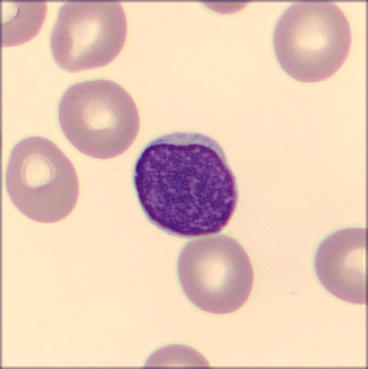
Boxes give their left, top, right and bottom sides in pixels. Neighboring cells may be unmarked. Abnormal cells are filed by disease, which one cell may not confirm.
Blood smear, cell morphology.
Lymphoblast: left=132, top=128, right=238, bottom=238